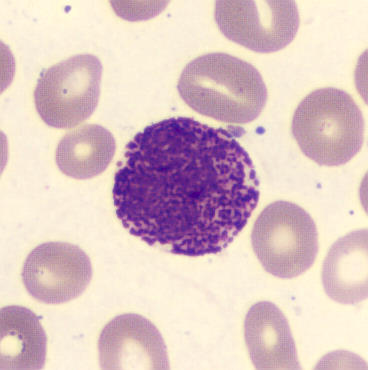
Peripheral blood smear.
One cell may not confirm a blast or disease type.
Classified as a basophil.